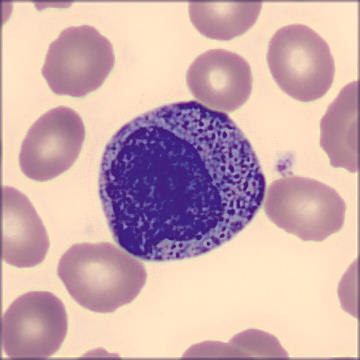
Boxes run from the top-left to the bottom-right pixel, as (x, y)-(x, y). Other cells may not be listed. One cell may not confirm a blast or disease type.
Blood smear, cell morphology.
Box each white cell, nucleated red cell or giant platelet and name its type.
Acute promyelocytic leukemia (AML-M3) cell: (95, 99)-(267, 263)